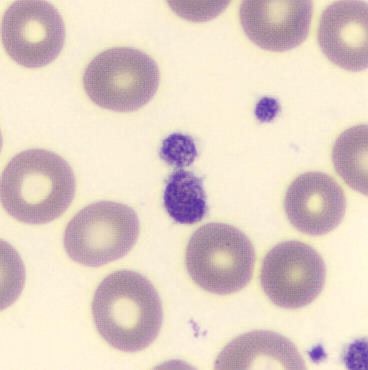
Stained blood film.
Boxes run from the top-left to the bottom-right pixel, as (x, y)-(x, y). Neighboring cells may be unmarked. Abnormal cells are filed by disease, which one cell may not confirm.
Giant platelet: (337, 334)-(368, 370)